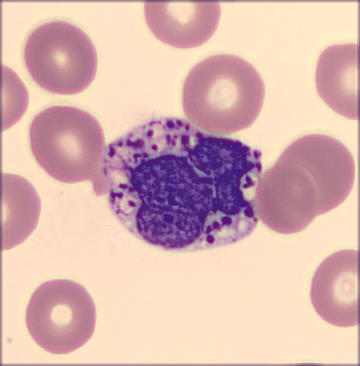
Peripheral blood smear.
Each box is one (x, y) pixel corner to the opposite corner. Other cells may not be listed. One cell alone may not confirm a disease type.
(98, 114) to (262, 255): basophil